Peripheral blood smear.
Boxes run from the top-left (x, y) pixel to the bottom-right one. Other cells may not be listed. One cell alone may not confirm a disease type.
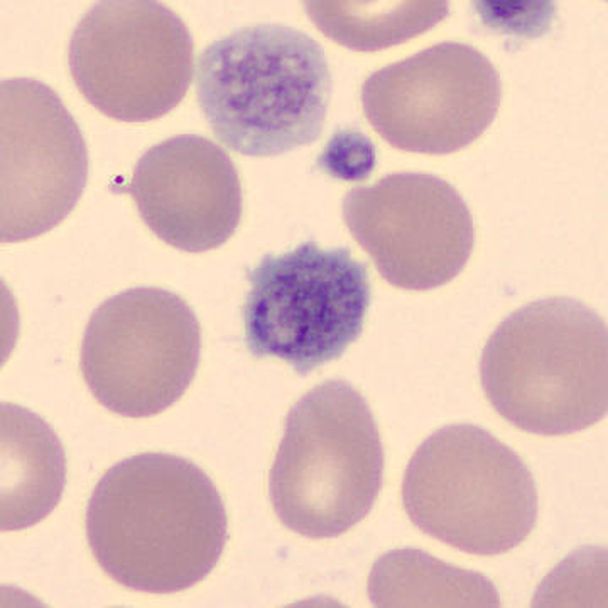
Giant platelet: (194, 21) to (333, 156)